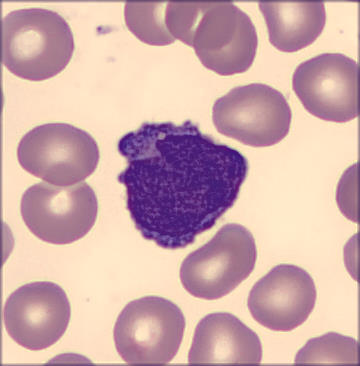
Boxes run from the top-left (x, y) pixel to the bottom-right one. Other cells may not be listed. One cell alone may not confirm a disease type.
Blood smear, cell morphology.
Acute promyelocytic leukemia (AML-M3) cell: (115, 117) to (249, 251)